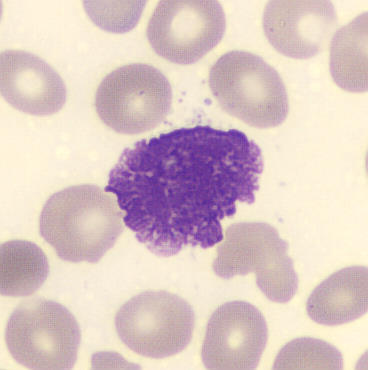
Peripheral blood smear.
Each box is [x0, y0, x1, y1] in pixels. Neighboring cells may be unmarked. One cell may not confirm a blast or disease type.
Lysed cell: [104, 120, 264, 258]